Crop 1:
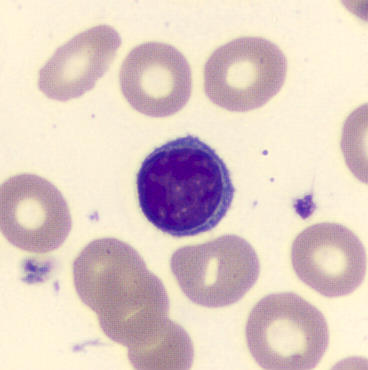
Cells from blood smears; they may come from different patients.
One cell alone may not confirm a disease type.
Lymphocyte.
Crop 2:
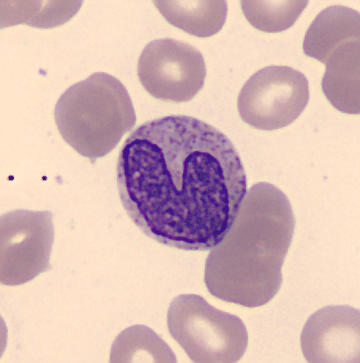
Metamyelocyte.
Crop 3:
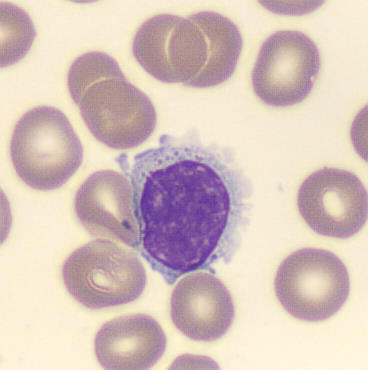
Large granular lymphocyte.